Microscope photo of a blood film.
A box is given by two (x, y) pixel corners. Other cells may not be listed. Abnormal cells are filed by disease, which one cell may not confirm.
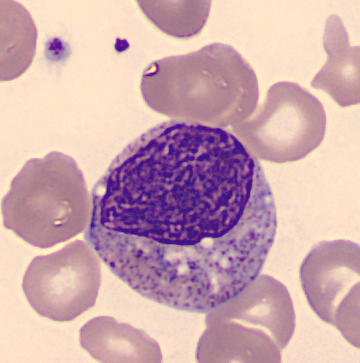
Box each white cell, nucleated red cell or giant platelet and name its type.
Myelocyte: (87, 116)-(278, 315)